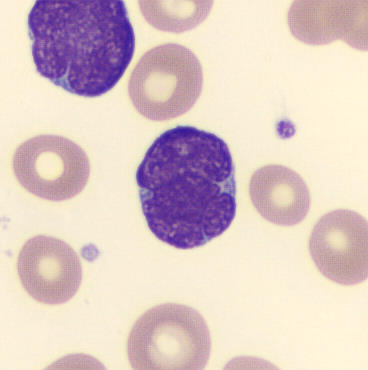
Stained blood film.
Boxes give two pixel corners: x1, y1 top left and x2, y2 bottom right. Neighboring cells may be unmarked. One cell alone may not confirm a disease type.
Mantle cell lymphoma cell: x1=24 y1=0 x2=137 y2=99
Mantle cell lymphoma cell: x1=133 y1=122 x2=240 y2=251